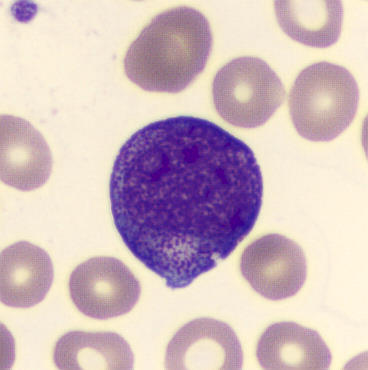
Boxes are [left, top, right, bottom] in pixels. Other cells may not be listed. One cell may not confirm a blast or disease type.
Stained blood film.
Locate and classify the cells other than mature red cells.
Promyelocyte: [105, 113, 266, 290]